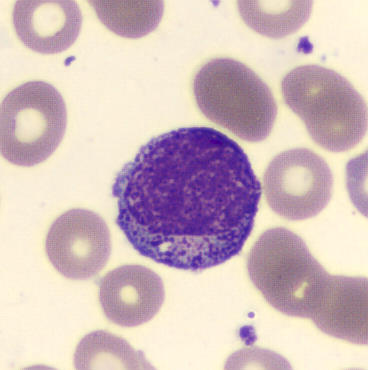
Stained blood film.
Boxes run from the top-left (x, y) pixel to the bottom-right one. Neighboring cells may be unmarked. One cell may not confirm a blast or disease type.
Promyelocyte: (110, 122) to (262, 275)